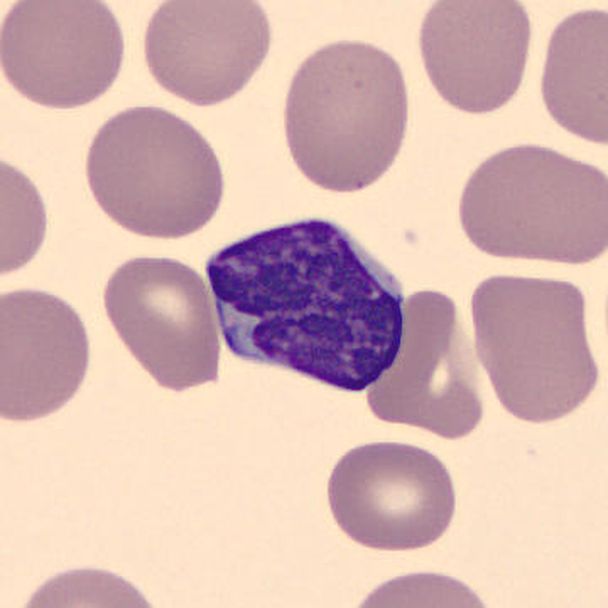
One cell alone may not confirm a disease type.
Blood smear, cell morphology.
Classified as a chronic lymphocytic leukemia cell.